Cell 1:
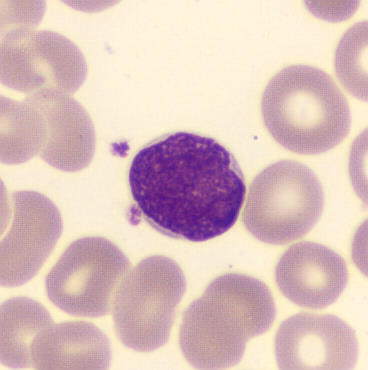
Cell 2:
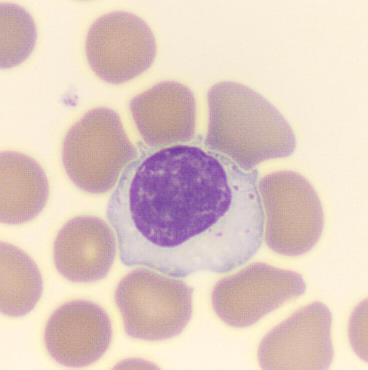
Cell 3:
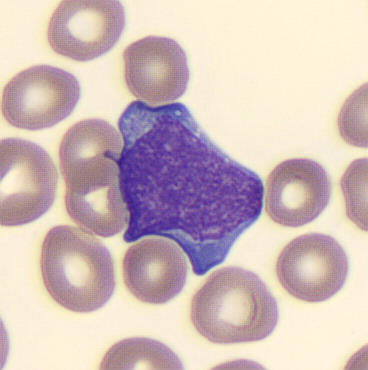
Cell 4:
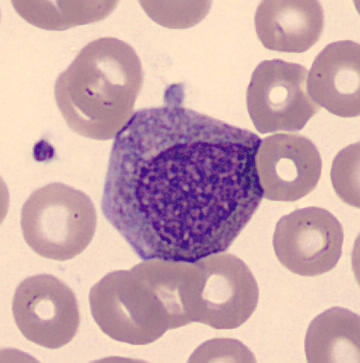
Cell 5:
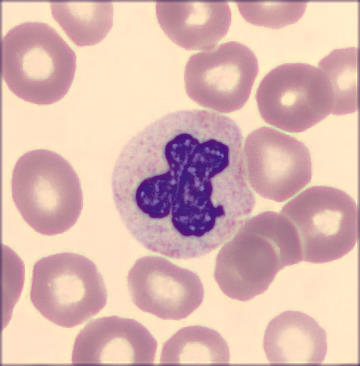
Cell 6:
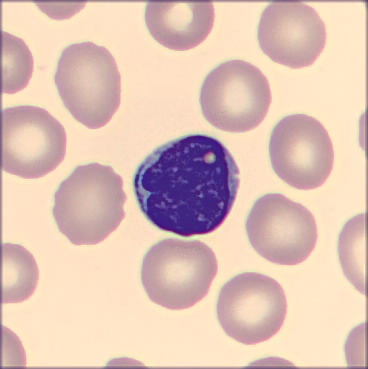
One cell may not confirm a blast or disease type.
Separate pictures from peripheral blood smears.
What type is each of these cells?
Cell 1: myeloblast
Cell 2: large granular lymphocyte
Cell 3: undifferentiated blast
Cell 4: myelocyte
Cell 5: neutrophil
Cell 6: chronic lymphocytic leukemia cell